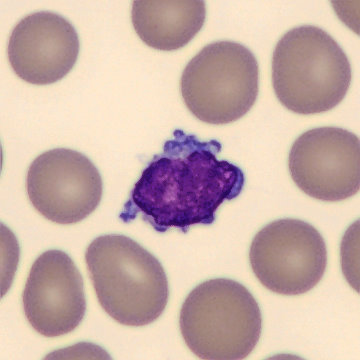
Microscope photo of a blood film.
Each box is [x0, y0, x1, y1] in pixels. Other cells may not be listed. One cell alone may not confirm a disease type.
Follicular lymphoma cell: [119, 127, 246, 235]